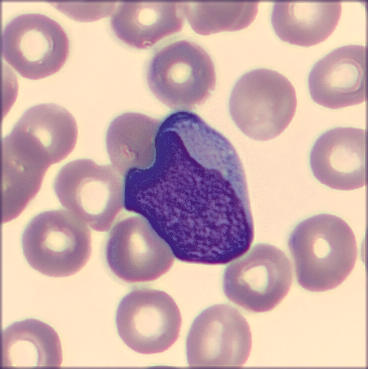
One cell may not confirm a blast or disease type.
Stained blood film.
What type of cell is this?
Undifferentiated blast.